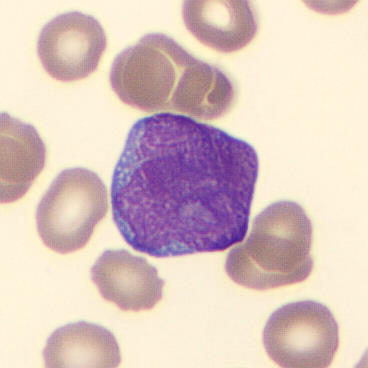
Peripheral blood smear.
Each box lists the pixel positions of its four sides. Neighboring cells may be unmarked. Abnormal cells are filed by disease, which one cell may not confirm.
Acute promyelocytic leukemia (AML-M3) cell: left=103, top=111, right=261, bottom=261